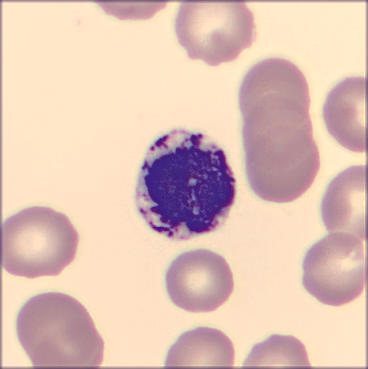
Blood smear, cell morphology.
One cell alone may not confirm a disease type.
The cell is a basophil.